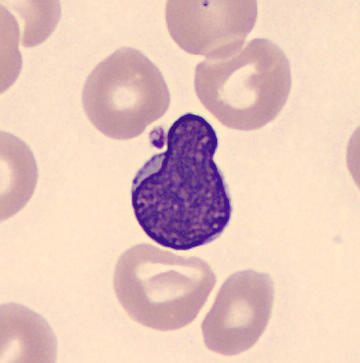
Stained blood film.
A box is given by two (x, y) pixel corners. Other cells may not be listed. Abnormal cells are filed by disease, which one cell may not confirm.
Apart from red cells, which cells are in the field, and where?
Lymphocyte: (129, 112)-(233, 254)